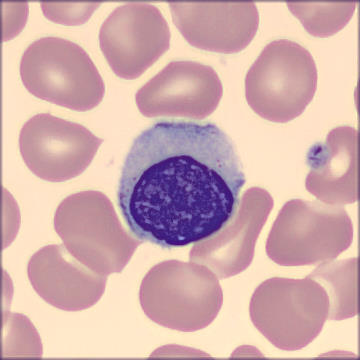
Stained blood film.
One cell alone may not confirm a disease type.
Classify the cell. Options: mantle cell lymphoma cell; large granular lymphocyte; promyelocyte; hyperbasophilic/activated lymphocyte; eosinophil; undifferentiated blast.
Large granular lymphocyte.